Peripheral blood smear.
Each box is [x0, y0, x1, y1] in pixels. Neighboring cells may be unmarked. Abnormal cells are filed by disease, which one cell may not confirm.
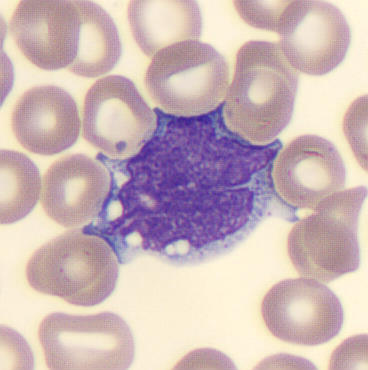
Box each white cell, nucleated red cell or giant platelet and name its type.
Hyperbasophilic/activated lymphocyte: [81, 102, 288, 270]